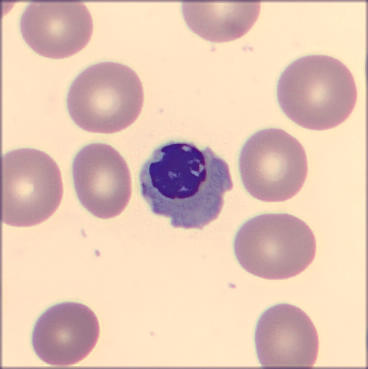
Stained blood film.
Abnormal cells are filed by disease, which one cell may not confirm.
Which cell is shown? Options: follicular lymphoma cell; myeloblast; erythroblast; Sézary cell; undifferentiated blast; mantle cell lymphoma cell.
Erythroblast.